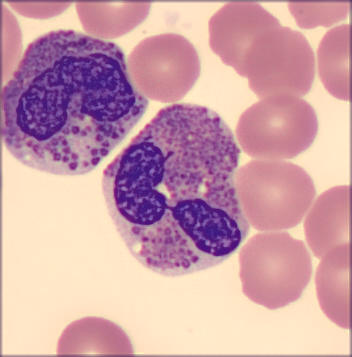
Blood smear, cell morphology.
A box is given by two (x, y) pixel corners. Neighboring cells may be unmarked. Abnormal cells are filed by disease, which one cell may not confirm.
(0, 28)-(149, 180): eosinophil
(98, 102)-(249, 278): eosinophil